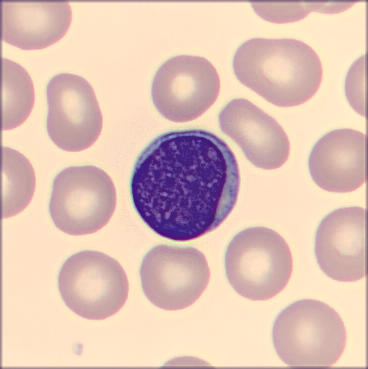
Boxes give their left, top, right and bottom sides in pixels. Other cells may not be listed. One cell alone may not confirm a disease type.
Peripheral blood smear.
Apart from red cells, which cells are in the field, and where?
Chronic lymphocytic leukemia cell: left=128, top=126, right=241, bottom=241